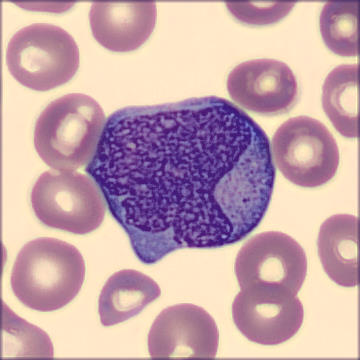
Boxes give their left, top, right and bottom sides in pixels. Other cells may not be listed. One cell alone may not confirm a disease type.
Blood smear, cell morphology.
left=85, top=92, right=278, bottom=262: acute promyelocytic leukemia (AML-M3) cell